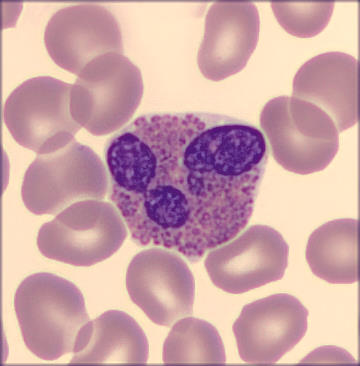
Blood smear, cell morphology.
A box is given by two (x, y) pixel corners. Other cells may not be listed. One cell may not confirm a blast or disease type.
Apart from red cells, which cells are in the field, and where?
Eosinophil: (104, 108)-(269, 259)